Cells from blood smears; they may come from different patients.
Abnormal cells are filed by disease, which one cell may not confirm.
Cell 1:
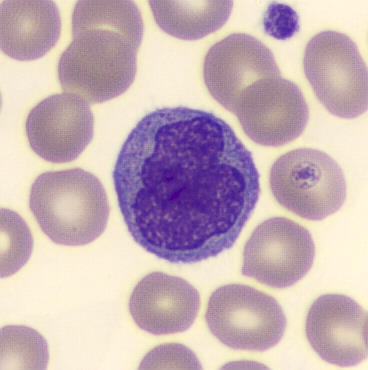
Monocyte.
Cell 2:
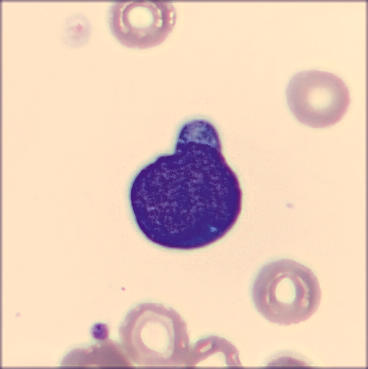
Lymphoblast.
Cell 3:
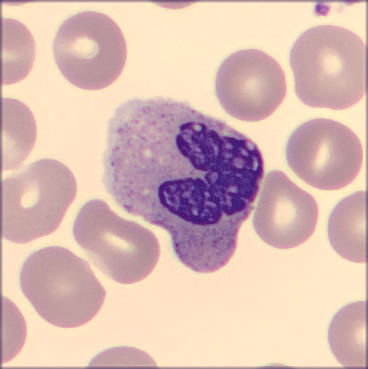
Neutrophil.
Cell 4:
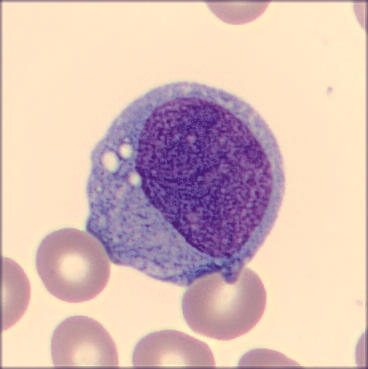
Monoblast.
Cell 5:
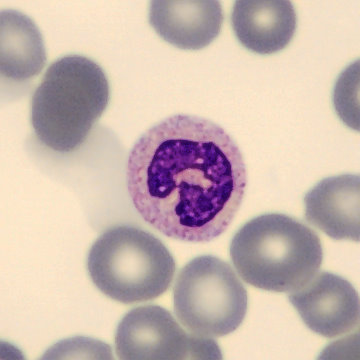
Neutrophil.
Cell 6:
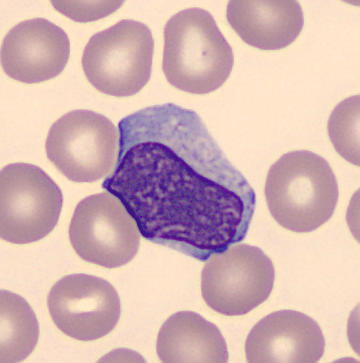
Hyperbasophilic/activated lymphocyte.